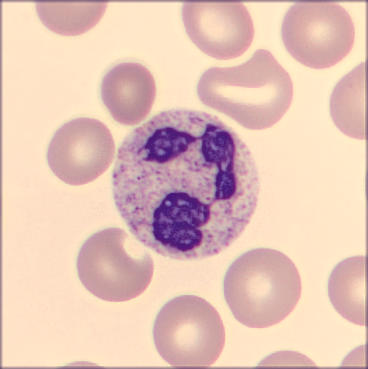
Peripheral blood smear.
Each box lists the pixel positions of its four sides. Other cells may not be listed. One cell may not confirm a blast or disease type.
left=111, top=106, right=258, bottom=260: neutrophil